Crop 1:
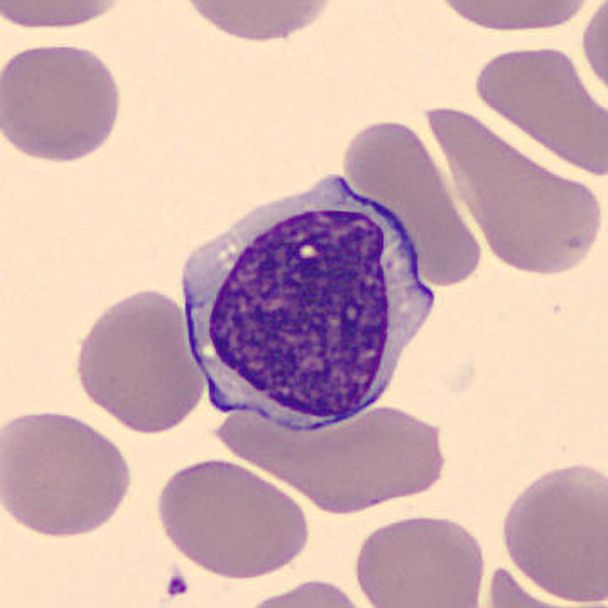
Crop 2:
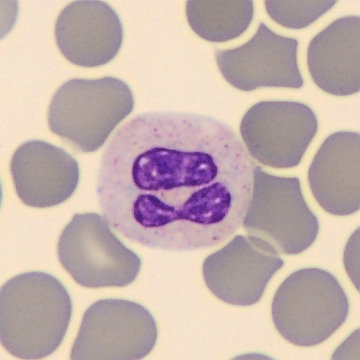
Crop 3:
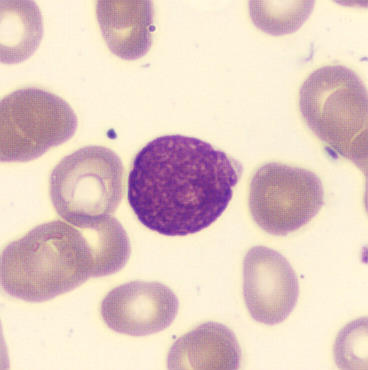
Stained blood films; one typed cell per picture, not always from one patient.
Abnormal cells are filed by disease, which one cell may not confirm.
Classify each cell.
Crop 1: marginal zone lymphoma cell
Crop 2: neutrophil
Crop 3: lymphoblast